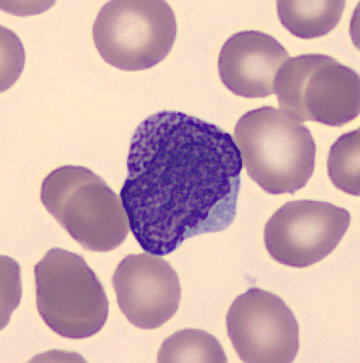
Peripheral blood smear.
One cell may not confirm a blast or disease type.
Large granular lymphocyte.